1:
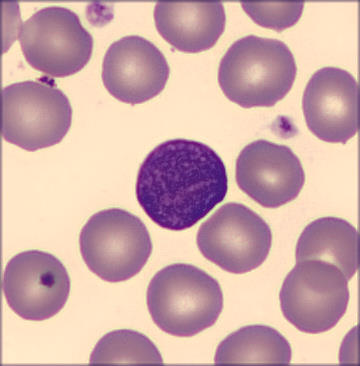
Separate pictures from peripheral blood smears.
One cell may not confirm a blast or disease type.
Follicular lymphoma cell.
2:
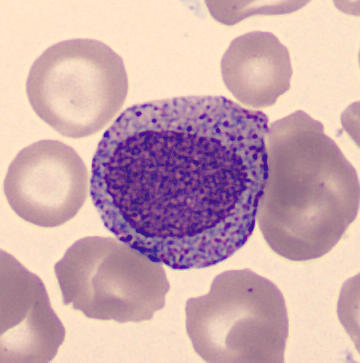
Promyelocyte.
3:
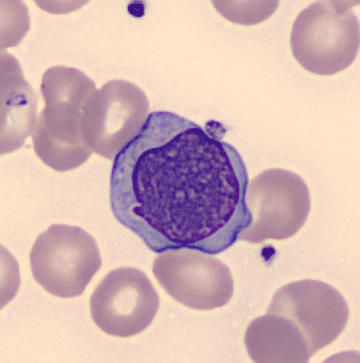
Hyperbasophilic/activated lymphocyte.
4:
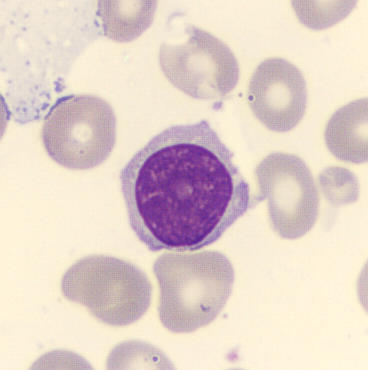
Lymphocyte.
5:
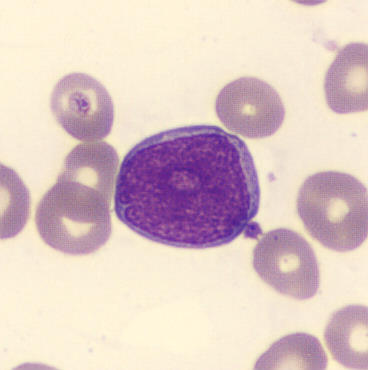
Myeloblast.
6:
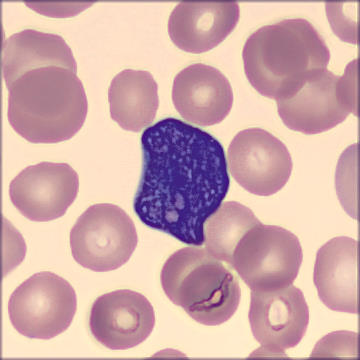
Lymphoblast.
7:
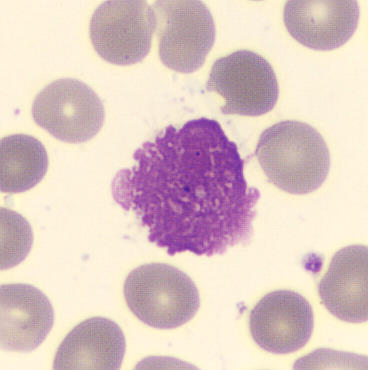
Lysed cell.
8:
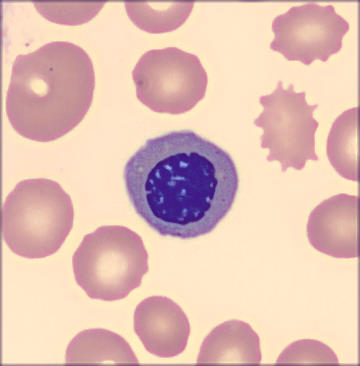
Erythroblast.